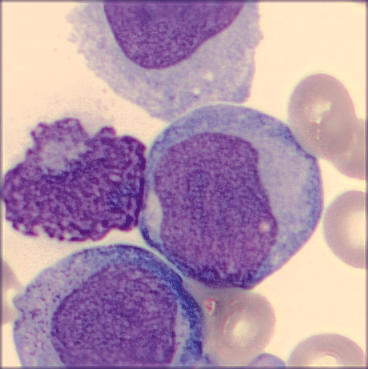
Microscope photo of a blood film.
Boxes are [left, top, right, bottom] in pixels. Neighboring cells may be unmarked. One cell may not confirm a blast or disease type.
4 cells are marked: monoblast (2), lysed cell (1) and monocyte (1).
[3, 249, 199, 369]: monoblast
[5, 105, 138, 245]: lysed cell
[69, 0, 265, 113]: monocyte
[139, 101, 323, 291]: monoblast